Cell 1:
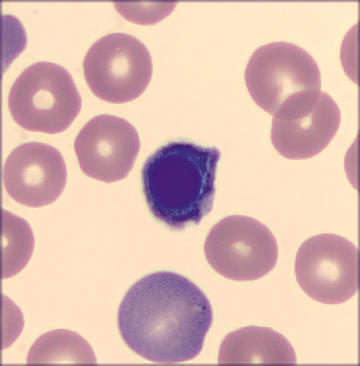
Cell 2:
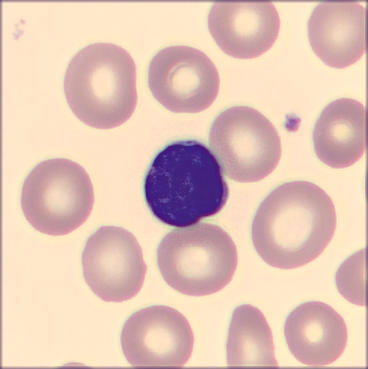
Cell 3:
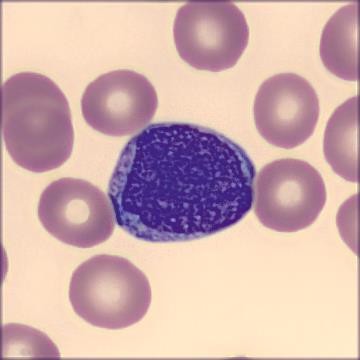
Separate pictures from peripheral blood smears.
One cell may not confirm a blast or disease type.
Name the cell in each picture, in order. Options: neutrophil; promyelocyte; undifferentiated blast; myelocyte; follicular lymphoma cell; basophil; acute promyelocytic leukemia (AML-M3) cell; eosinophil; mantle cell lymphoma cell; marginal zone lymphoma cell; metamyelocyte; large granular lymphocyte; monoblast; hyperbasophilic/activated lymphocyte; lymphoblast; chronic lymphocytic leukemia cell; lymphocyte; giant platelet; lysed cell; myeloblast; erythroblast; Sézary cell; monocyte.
Cell 1: erythroblast
Cell 2: chronic lymphocytic leukemia cell
Cell 3: myeloblast